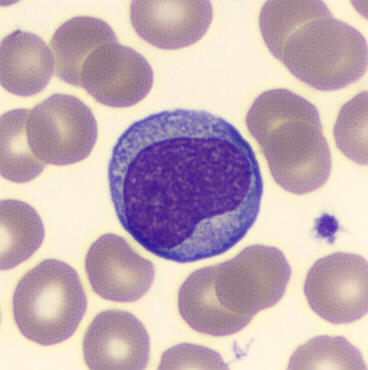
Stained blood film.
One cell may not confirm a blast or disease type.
The cell is a hyperbasophilic/activated lymphocyte.